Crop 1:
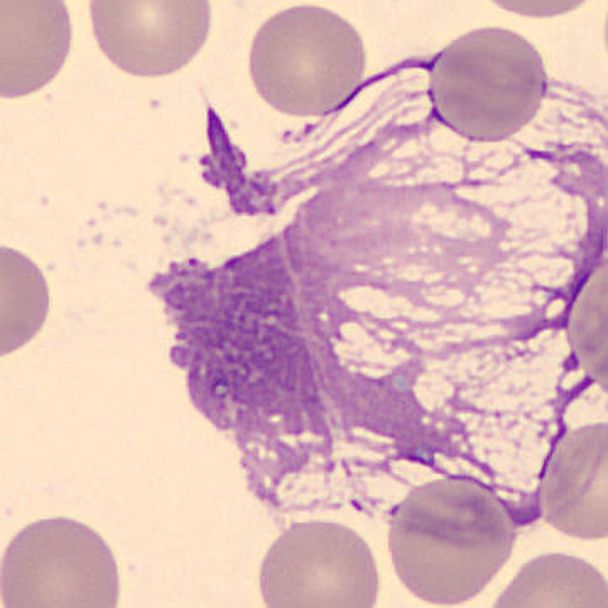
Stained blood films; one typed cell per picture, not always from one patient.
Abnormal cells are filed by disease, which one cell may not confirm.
Lysed cell.
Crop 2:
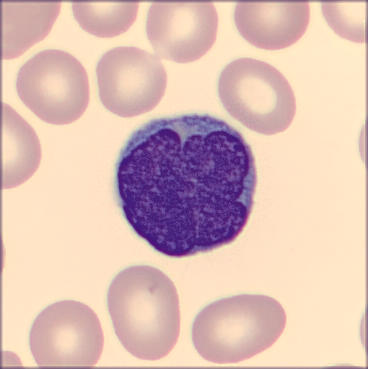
Sézary cell.
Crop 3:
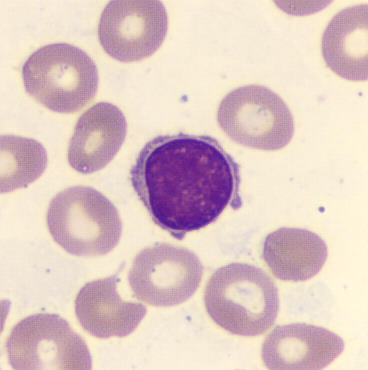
Lymphocyte.
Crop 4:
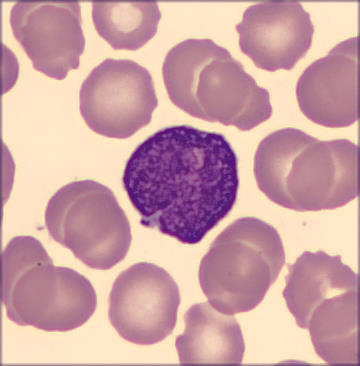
Mantle cell lymphoma cell.